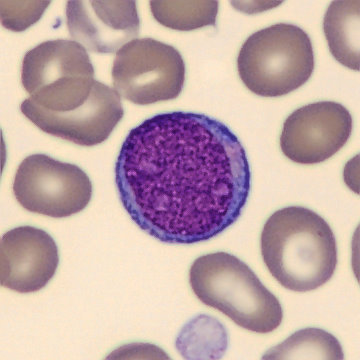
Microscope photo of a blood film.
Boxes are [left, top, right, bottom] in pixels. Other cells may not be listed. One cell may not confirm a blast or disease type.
Undifferentiated blast: [112, 106, 255, 247]